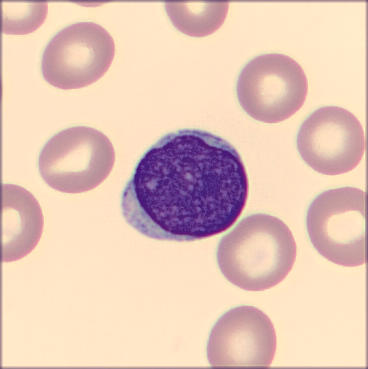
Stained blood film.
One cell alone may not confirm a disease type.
Cell type: lymphocyte.